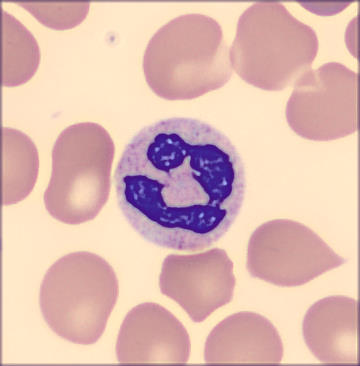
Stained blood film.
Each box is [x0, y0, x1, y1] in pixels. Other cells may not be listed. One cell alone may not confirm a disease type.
Neutrophil: [113, 115, 248, 253]